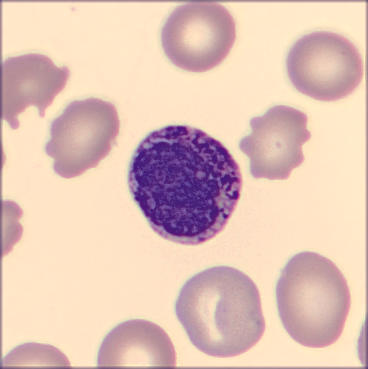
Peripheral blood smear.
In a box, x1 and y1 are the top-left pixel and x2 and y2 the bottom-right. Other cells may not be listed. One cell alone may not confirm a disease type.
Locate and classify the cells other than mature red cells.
Basophil: x1=127 y1=122 x2=243 y2=245